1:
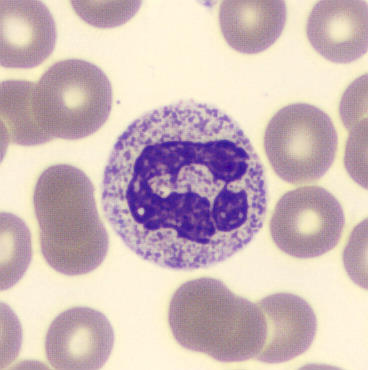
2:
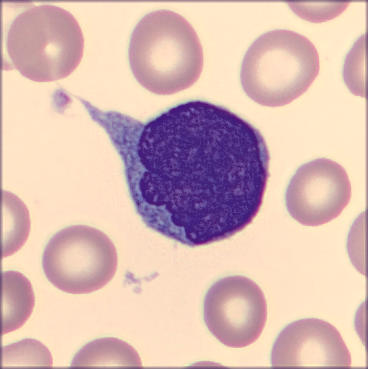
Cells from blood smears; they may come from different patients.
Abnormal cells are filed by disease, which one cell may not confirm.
1: neutrophil
2: Sézary cell